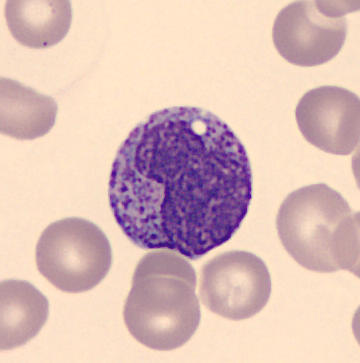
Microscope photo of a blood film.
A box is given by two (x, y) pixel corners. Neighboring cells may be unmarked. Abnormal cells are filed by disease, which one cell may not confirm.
Myelocyte: (104, 102)-(253, 259)